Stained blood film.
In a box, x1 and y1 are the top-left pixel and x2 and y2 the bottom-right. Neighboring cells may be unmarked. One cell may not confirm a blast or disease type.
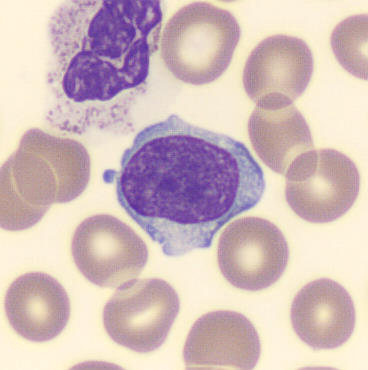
Neutrophil: x1=36 y1=0 x2=161 y2=136
Hyperbasophilic/activated lymphocyte: x1=114 y1=113 x2=266 y2=258